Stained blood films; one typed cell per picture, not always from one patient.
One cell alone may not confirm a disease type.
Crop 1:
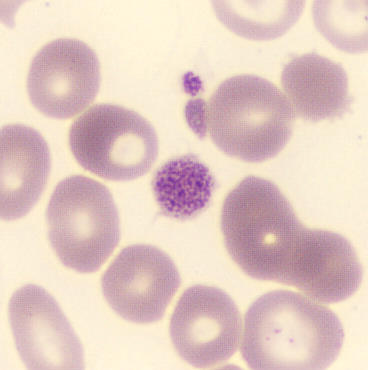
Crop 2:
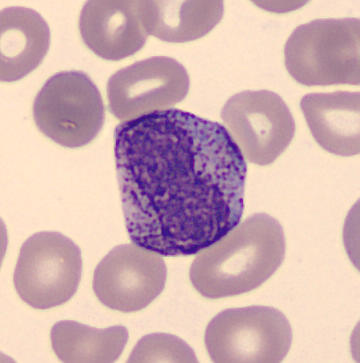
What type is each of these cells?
Crop 1: giant platelet
Crop 2: metamyelocyte